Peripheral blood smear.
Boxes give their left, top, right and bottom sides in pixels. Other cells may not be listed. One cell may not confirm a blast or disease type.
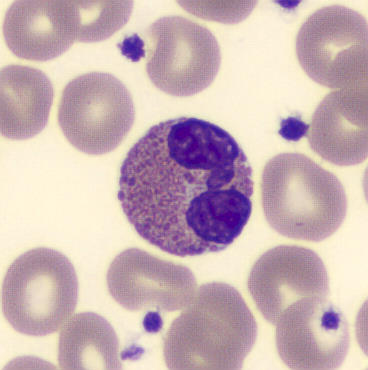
Eosinophil: left=115, top=114, right=256, bottom=260